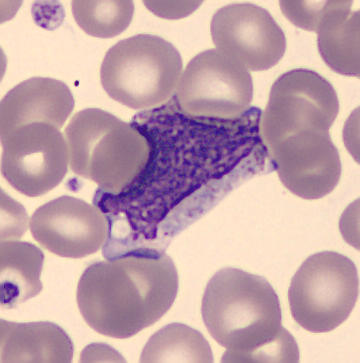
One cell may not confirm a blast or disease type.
Microscope photo of a blood film.
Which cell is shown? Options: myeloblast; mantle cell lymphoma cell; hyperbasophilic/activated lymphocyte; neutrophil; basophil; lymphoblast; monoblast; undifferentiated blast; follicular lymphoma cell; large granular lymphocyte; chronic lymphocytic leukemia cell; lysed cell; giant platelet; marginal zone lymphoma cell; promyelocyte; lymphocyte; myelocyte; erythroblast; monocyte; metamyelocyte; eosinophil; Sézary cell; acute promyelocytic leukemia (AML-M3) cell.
Myelocyte.